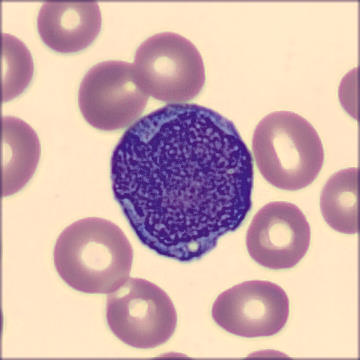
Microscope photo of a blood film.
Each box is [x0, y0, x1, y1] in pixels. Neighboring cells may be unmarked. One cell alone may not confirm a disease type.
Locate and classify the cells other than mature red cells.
Acute promyelocytic leukemia (AML-M3) cell: [108, 102, 255, 262]